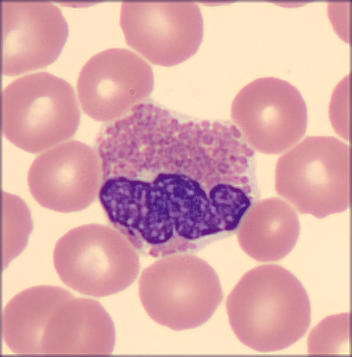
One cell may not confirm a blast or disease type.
Microscope photo of a blood film.
This is an eosinophil.